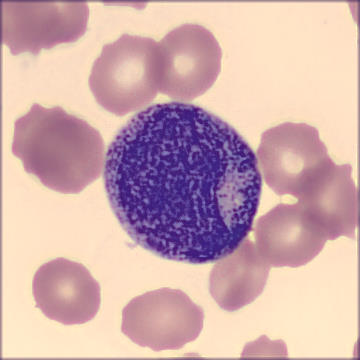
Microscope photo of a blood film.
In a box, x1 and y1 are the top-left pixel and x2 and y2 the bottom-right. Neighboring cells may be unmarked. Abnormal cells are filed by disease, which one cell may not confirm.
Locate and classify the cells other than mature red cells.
Promyelocyte: x1=102 y1=100 x2=262 y2=265